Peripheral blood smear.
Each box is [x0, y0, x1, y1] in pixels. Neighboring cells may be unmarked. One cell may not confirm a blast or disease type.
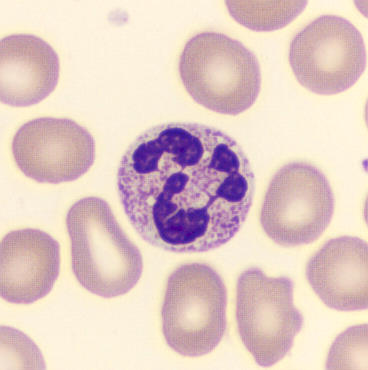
Neutrophil: [114, 118, 258, 257]